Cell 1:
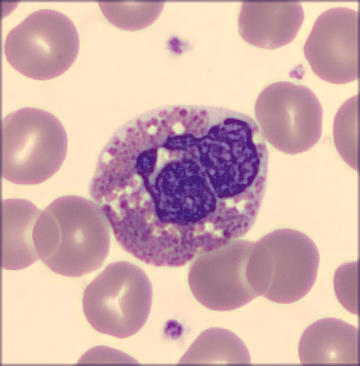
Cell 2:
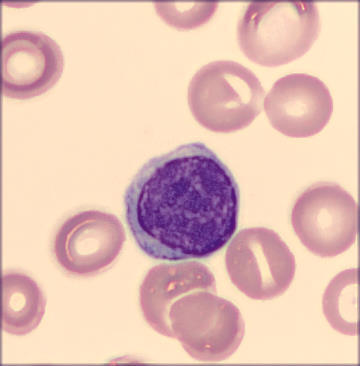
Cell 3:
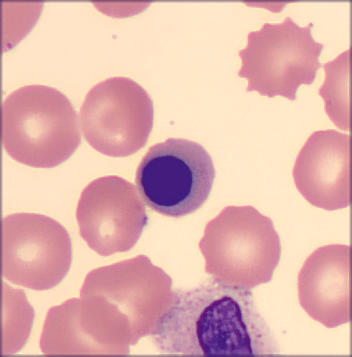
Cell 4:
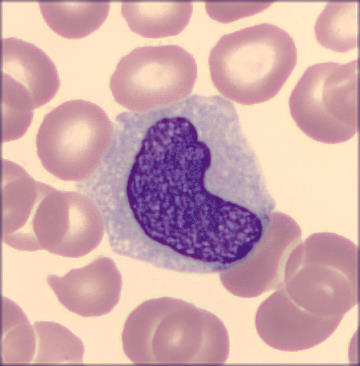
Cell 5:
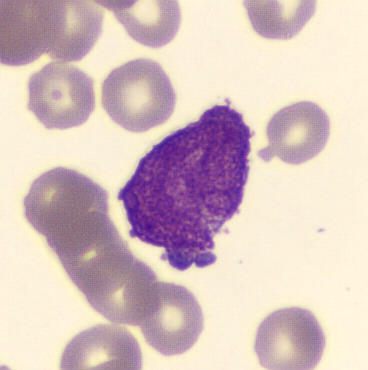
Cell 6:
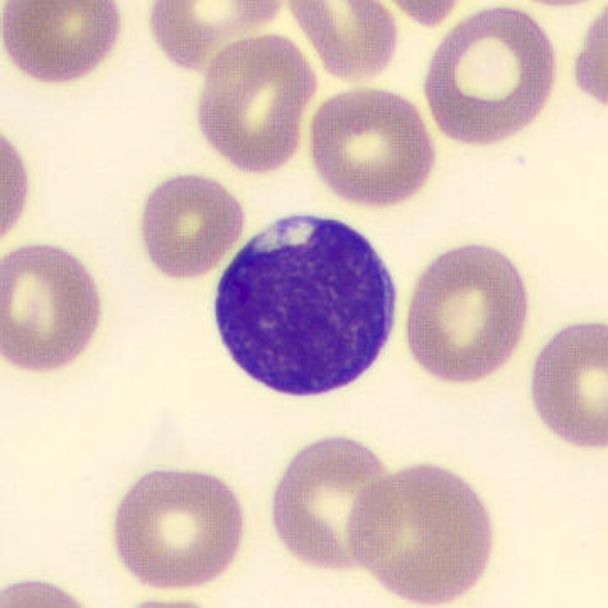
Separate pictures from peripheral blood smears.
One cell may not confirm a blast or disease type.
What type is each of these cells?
Cell 1: eosinophil
Cell 2: chronic lymphocytic leukemia cell
Cell 3: erythroblast
Cell 4: monocyte
Cell 5: acute promyelocytic leukemia (AML-M3) cell
Cell 6: myeloblast